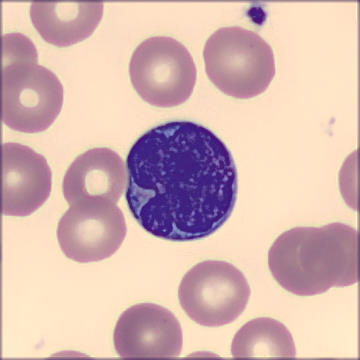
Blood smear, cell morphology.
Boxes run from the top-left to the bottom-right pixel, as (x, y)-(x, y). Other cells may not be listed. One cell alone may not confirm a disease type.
Undifferentiated blast: (125, 117)-(239, 243)